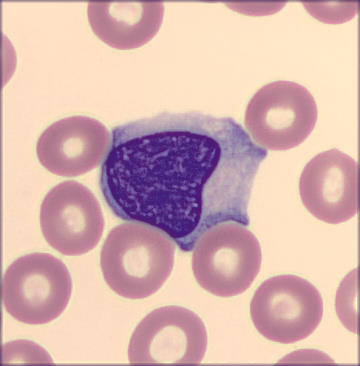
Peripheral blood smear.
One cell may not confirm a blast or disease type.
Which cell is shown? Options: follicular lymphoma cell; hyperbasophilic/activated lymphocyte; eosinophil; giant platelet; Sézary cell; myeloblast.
This is a hyperbasophilic/activated lymphocyte.